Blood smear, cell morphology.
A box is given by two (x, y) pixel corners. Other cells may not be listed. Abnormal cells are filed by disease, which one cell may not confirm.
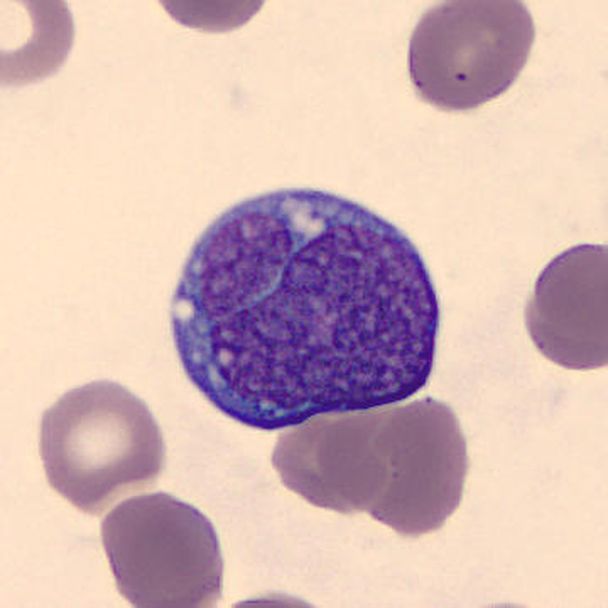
Myeloblast: (165, 184)-(445, 430)